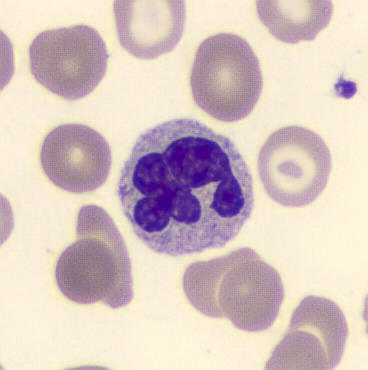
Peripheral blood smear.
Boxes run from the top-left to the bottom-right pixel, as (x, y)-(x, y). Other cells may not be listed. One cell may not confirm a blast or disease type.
(114, 115)-(257, 260): neutrophil